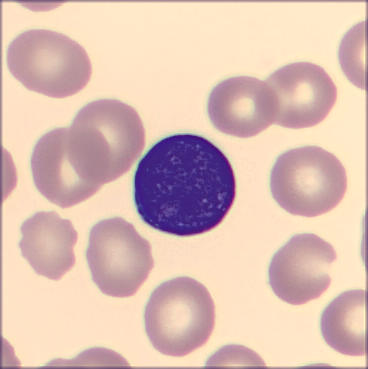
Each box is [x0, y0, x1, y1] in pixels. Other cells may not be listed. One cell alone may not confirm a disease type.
Microscope photo of a blood film.
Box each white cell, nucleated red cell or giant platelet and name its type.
Lymphoblast: [131, 130, 237, 237]